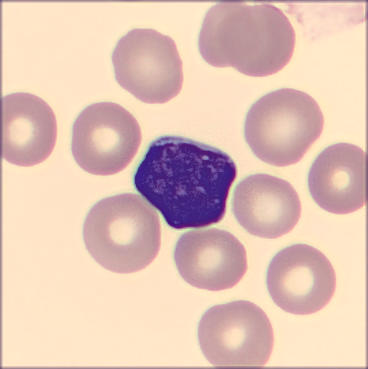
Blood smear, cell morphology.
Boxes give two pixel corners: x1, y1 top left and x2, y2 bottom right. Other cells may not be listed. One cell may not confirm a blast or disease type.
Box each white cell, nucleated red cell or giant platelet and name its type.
Chronic lymphocytic leukemia cell: x1=133 y1=133 x2=236 y2=229